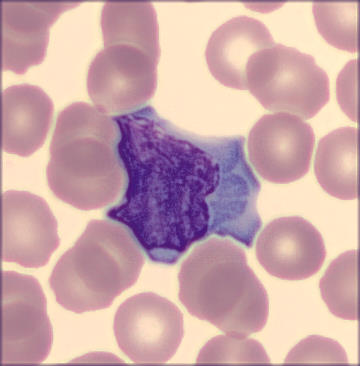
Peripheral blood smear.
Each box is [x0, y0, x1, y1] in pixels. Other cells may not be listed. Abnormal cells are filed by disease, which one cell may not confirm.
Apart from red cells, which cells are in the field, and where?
Hyperbasophilic/activated lymphocyte: [107, 105, 261, 266]